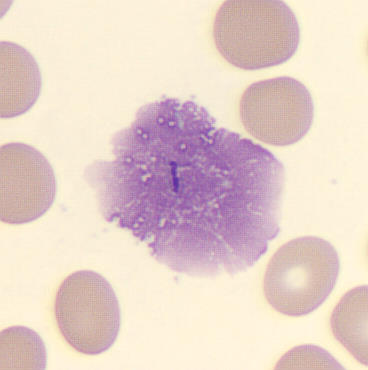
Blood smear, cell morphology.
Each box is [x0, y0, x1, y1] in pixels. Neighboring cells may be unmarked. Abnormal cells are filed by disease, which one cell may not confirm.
Lysed cell: [95, 96, 286, 279]